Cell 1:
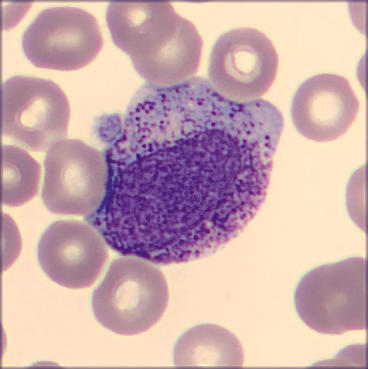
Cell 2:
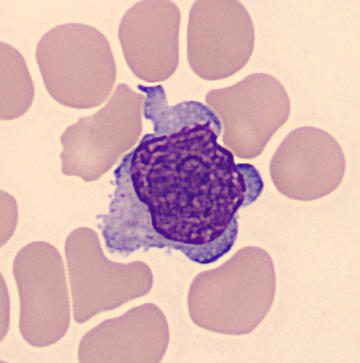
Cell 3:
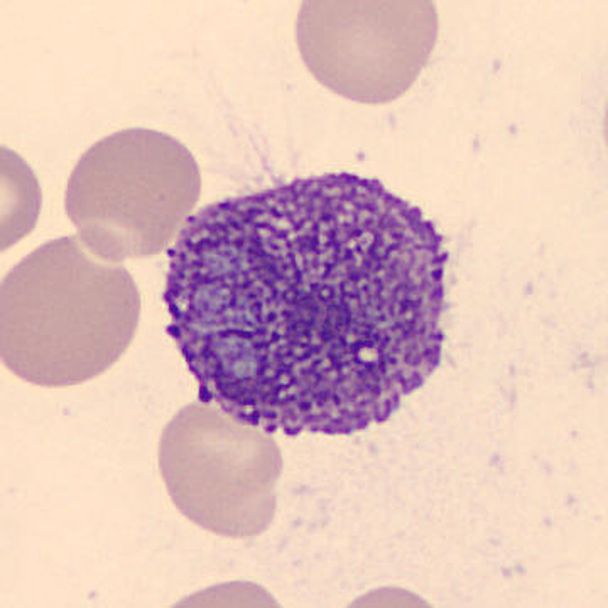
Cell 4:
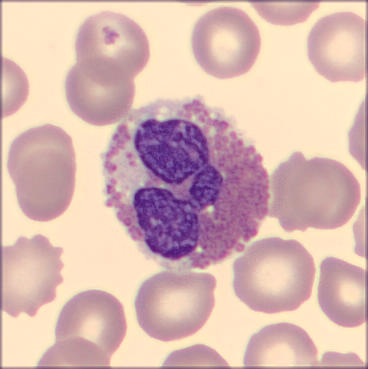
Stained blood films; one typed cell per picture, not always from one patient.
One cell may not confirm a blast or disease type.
Cell 1: promyelocyte
Cell 2: hyperbasophilic/activated lymphocyte
Cell 3: lysed cell
Cell 4: eosinophil